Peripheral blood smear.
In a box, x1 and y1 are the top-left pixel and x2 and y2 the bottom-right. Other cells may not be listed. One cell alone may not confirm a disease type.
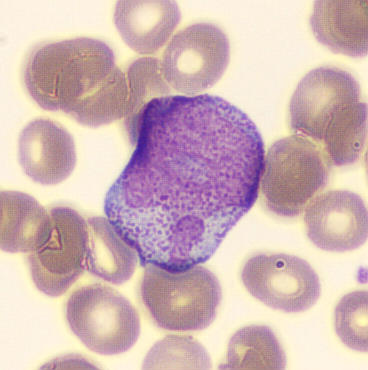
Acute promyelocytic leukemia (AML-M3) cell: x1=99 y1=89 x2=272 y2=274